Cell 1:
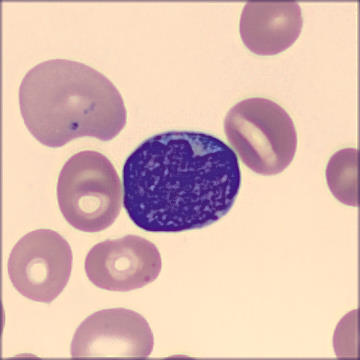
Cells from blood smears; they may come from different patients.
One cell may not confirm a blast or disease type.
Lymphoblast.
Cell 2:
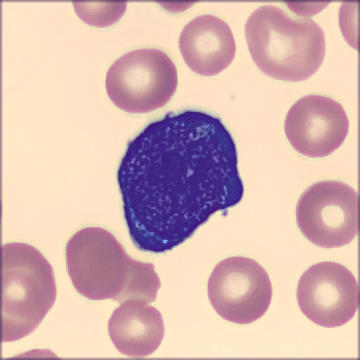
Acute promyelocytic leukemia (AML-M3) cell.
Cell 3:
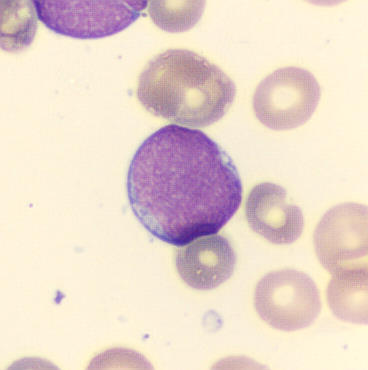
Lymphoblast.
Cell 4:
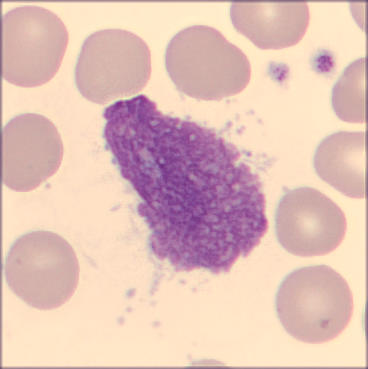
Lysed cell.